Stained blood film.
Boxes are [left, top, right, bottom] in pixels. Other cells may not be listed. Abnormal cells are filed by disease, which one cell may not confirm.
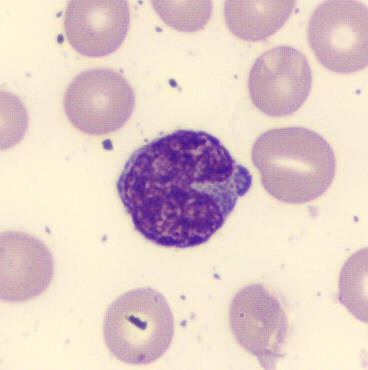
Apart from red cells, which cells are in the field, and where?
Lymphoblast: [114, 125, 251, 252]